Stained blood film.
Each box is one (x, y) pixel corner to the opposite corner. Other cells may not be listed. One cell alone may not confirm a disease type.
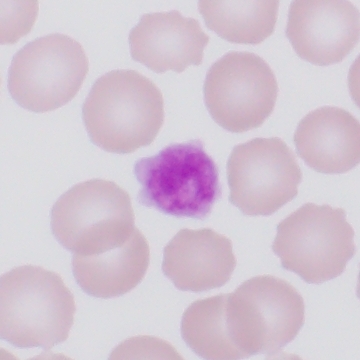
Giant platelet: (132, 138) to (220, 219)